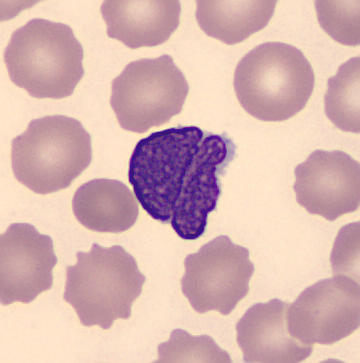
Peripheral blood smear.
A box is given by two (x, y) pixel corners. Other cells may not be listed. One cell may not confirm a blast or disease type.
Follicular lymphoma cell: (126, 121)-(235, 240)